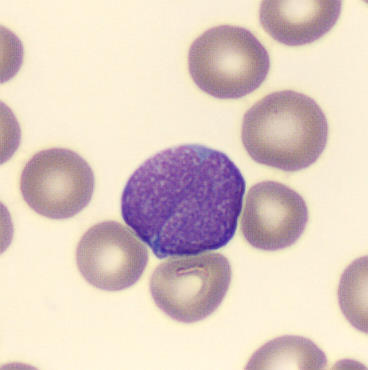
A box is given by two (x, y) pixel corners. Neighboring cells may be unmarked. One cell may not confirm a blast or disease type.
Stained blood film.
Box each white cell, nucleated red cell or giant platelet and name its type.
Undifferentiated blast: (119, 139)-(247, 259)